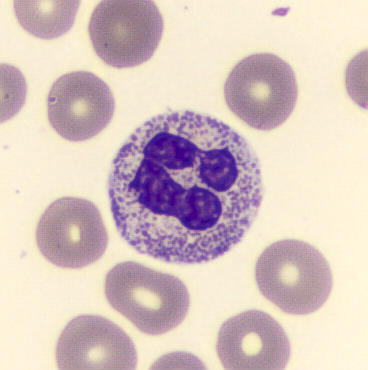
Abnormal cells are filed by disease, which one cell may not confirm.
Blood smear, cell morphology.
Classified as a neutrophil.